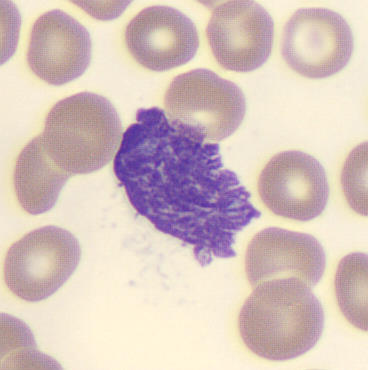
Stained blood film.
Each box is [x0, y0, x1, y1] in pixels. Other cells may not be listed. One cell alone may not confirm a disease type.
[110, 107, 259, 266]: lysed cell